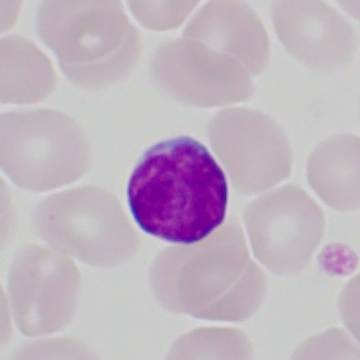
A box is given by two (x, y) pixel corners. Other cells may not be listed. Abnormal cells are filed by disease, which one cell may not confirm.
Stained blood film.
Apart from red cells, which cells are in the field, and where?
Follicular lymphoma cell: (122, 131)-(232, 247)